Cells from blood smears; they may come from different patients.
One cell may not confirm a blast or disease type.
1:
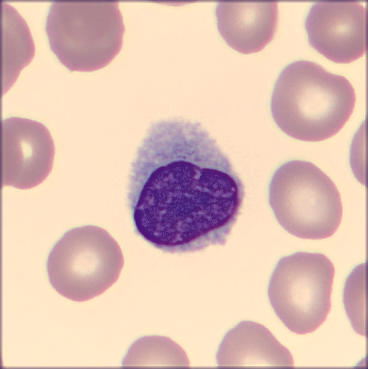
Lymphocyte.
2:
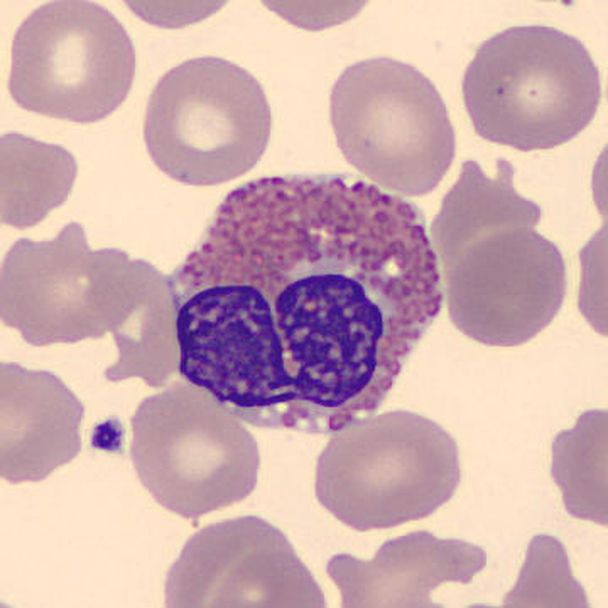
Eosinophil.
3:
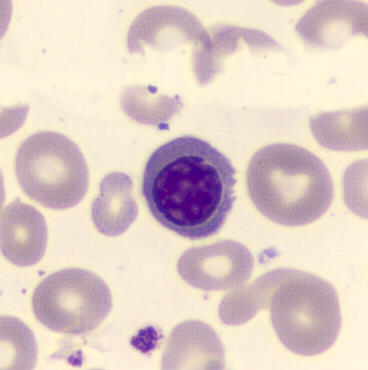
Erythroblast.
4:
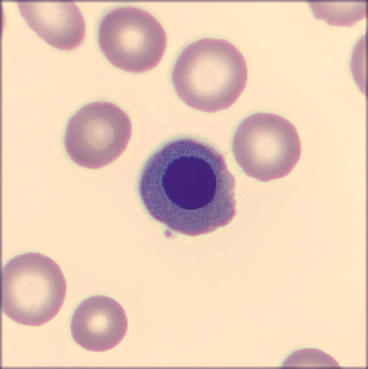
Erythroblast.